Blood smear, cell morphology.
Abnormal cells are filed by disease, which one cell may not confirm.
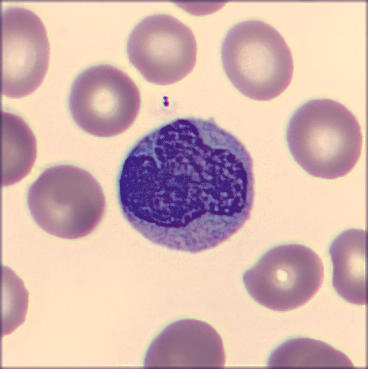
Monocyte.